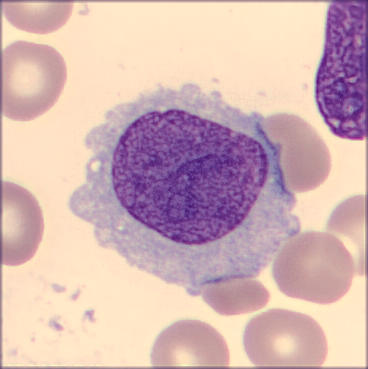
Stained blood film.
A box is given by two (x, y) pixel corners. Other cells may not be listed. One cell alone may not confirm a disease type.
Monoblast: (75, 81)-(298, 295)